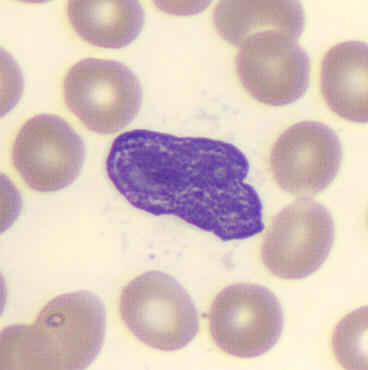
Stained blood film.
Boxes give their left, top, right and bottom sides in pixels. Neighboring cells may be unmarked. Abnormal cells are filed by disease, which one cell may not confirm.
Lysed cell: left=102, top=122, right=263, bottom=242